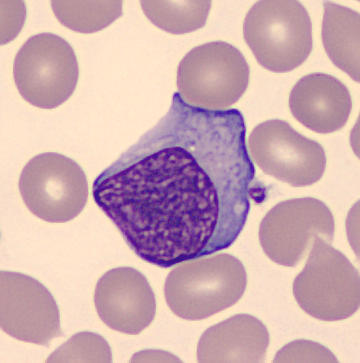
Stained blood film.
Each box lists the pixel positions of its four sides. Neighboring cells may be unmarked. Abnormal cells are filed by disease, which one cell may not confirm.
Hyperbasophilic/activated lymphocyte: left=93, top=95, right=255, bottom=271